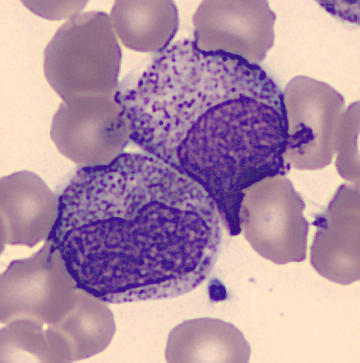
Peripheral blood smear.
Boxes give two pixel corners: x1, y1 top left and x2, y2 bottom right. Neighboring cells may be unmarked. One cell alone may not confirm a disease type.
x1=44 y1=152 x2=224 y2=302: promyelocyte
x1=128 y1=40 x2=272 y2=210: promyelocyte